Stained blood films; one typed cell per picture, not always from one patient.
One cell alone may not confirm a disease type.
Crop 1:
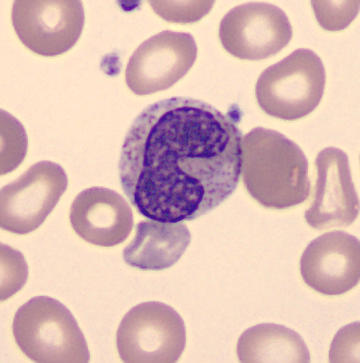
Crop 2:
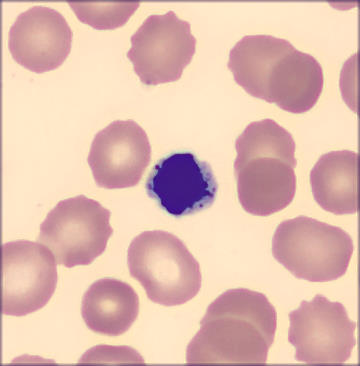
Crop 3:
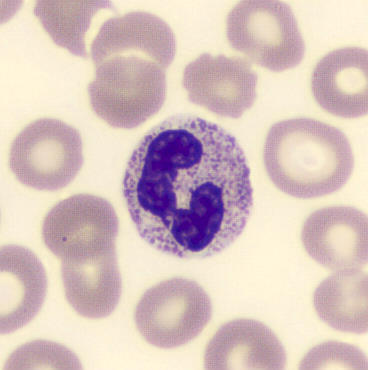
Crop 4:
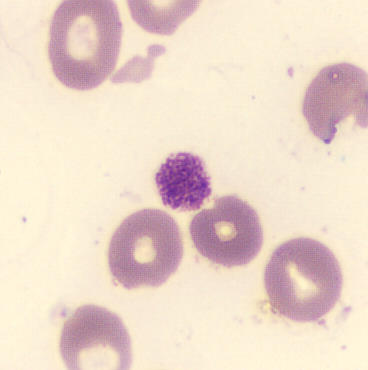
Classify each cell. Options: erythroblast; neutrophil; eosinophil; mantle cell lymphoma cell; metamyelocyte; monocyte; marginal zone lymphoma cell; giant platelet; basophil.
Crop 1: metamyelocyte
Crop 2: erythroblast
Crop 3: neutrophil
Crop 4: giant platelet